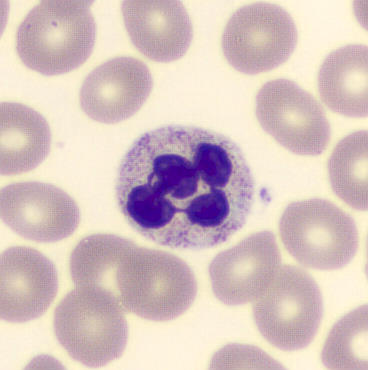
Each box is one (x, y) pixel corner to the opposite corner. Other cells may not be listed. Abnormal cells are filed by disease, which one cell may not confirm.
Peripheral blood smear.
Neutrophil: (115, 121) to (256, 252)